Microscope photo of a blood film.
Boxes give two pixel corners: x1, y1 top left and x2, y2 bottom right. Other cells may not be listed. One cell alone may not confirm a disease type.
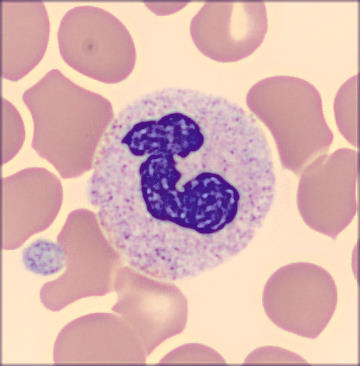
x1=90 y1=84 x2=272 y2=285: neutrophil